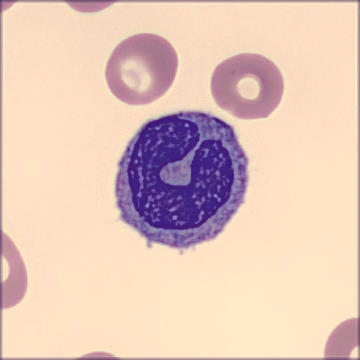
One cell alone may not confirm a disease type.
Microscope photo of a blood film.
Cell type: monocyte.